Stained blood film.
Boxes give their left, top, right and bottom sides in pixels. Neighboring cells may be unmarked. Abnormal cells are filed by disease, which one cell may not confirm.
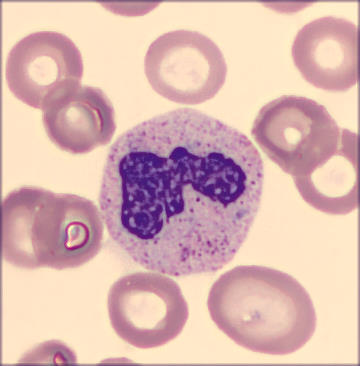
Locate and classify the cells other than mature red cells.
Neutrophil: left=97, top=106, right=265, bottom=278